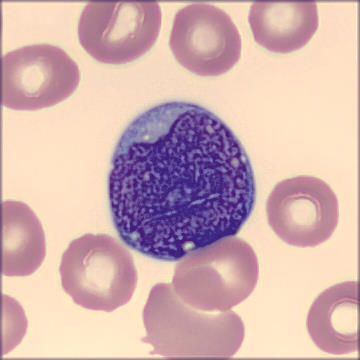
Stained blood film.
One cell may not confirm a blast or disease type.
Undifferentiated blast.